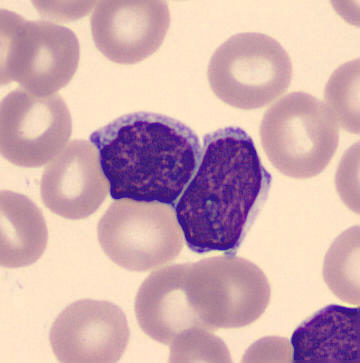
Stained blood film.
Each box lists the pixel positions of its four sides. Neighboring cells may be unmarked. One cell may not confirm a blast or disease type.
Chronic lymphocytic leukemia cell: left=90, top=107, right=201, bottom=204
Chronic lymphocytic leukemia cell: left=174, top=124, right=269, bottom=254